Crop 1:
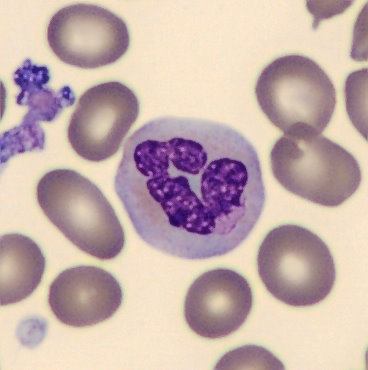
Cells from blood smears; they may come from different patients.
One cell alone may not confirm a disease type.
Neutrophil.
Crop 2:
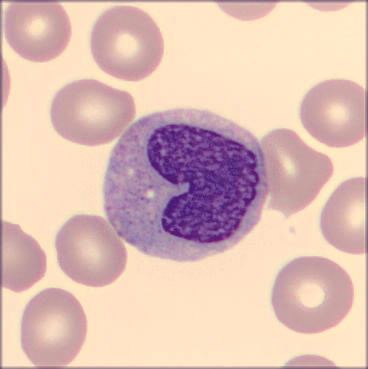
Monocyte.